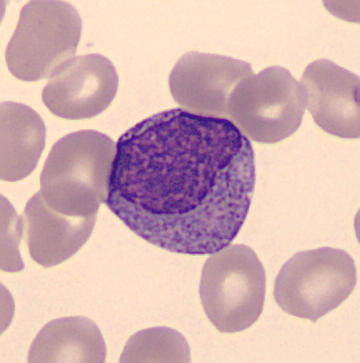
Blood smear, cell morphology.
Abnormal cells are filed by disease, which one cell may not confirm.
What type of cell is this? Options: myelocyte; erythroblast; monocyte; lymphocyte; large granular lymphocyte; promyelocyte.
This is a myelocyte.